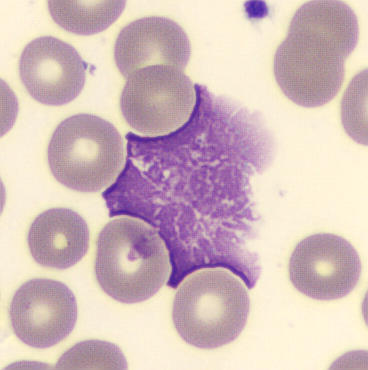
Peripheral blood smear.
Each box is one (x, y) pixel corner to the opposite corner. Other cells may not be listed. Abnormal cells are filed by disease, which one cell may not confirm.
Lysed cell: (103, 85) to (272, 292)